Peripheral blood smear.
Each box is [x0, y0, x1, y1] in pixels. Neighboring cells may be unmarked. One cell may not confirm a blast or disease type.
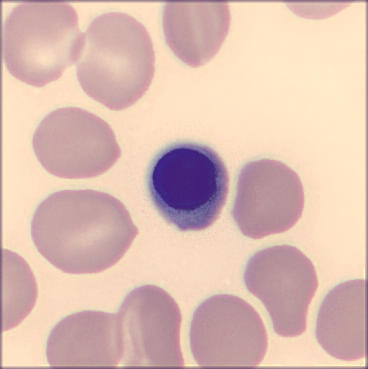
Erythroblast: [144, 138, 231, 231]